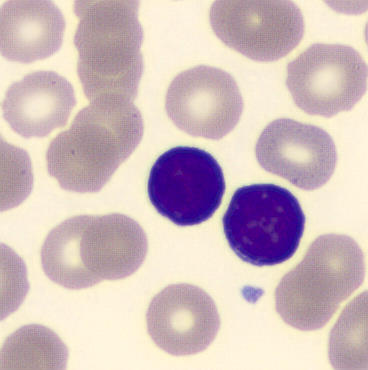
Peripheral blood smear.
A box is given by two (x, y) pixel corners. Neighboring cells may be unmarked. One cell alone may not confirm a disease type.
(143, 143)-(228, 226): chronic lymphocytic leukemia cell
(222, 180)-(306, 267): chronic lymphocytic leukemia cell